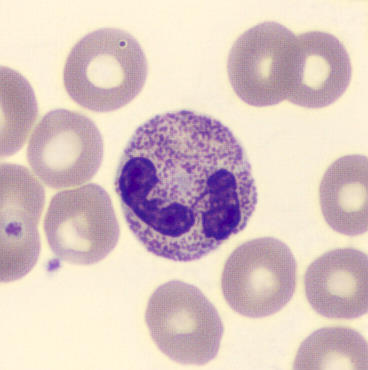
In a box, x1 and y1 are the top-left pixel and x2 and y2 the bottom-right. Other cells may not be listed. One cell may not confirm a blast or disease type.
Microscope photo of a blood film.
x1=113 y1=107 x2=260 y2=263: neutrophil